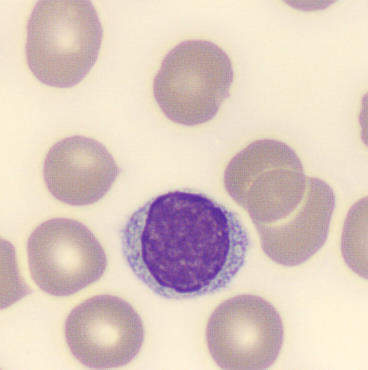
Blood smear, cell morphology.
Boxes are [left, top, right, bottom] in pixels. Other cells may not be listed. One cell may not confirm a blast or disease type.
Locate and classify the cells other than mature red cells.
Large granular lymphocyte: [119, 186, 251, 302]